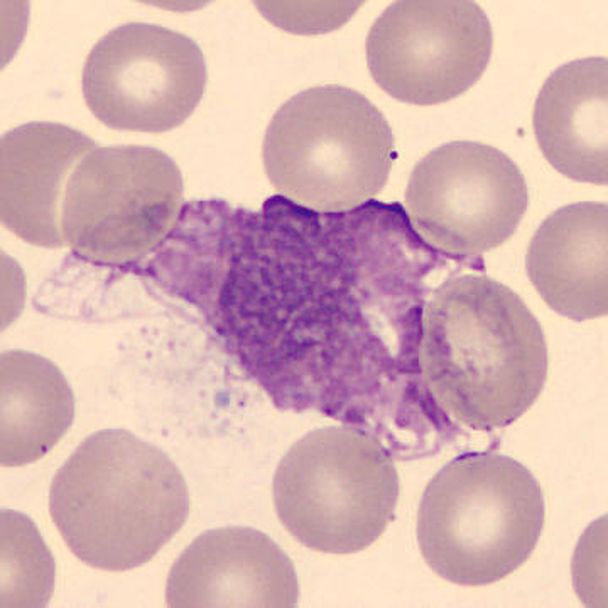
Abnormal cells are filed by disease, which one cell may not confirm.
Blood smear, cell morphology.
Cell type: lysed cell.